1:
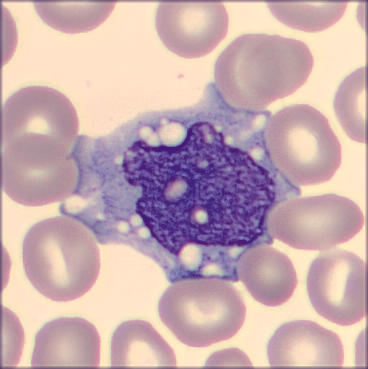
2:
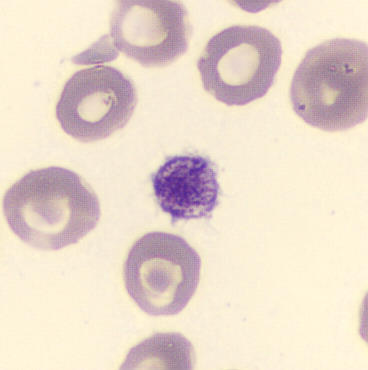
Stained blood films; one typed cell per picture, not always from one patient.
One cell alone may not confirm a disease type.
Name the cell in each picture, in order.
1: monocyte
2: giant platelet